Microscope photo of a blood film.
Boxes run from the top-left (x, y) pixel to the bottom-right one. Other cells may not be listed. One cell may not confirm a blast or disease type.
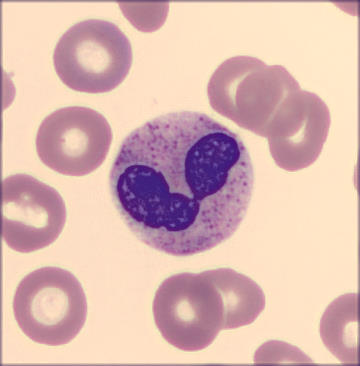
Neutrophil: (109, 109) to (254, 259)